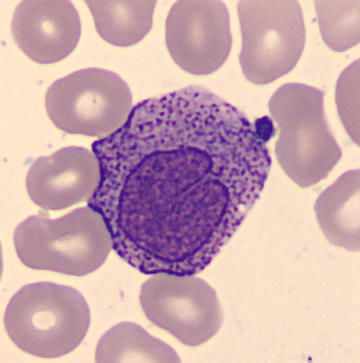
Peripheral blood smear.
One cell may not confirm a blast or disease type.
Promyelocyte.